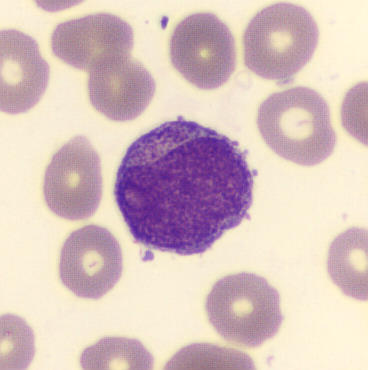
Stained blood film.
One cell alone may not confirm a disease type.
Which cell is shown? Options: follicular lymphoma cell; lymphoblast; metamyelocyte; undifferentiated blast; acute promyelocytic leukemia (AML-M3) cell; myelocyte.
This is an acute promyelocytic leukemia (AML-M3) cell.